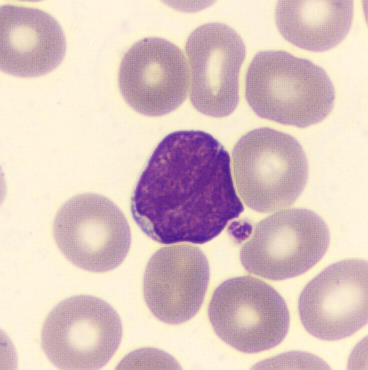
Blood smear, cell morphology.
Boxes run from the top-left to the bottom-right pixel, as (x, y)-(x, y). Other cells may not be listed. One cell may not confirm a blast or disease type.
Lymphocyte: (128, 127)-(244, 246)